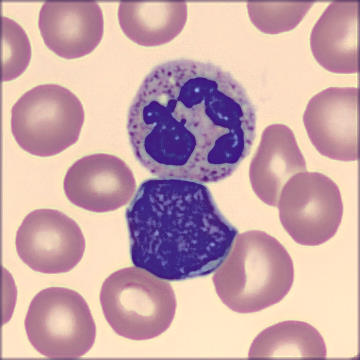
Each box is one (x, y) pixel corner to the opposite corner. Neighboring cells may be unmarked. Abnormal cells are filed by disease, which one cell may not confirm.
Blood smear, cell morphology.
(125, 173) to (238, 280): chronic lymphocytic leukemia cell